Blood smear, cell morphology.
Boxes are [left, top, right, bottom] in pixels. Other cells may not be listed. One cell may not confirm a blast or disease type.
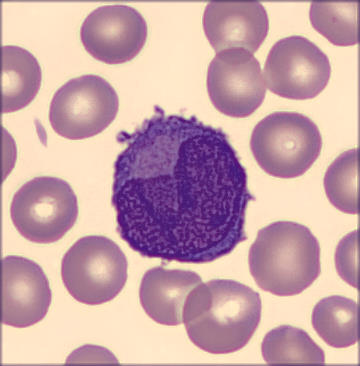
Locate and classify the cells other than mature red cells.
Acute promyelocytic leukemia (AML-M3) cell: [109, 109, 252, 266]